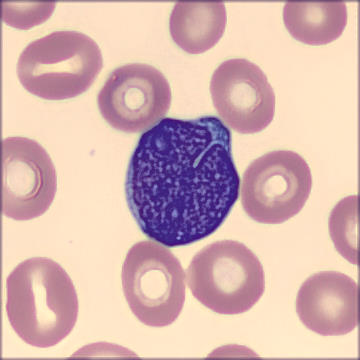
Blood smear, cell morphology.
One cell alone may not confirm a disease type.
The cell is an undifferentiated blast.